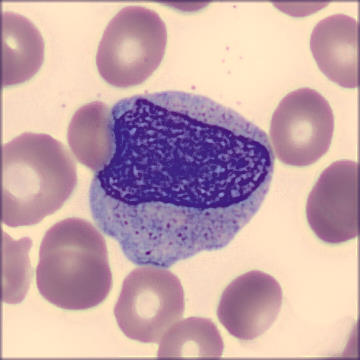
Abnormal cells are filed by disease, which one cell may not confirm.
Microscope photo of a blood film.
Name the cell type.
Acute promyelocytic leukemia (AML-M3) cell.